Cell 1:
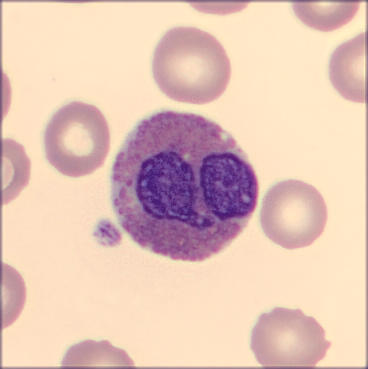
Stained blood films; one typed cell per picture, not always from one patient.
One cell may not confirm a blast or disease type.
Eosinophil.
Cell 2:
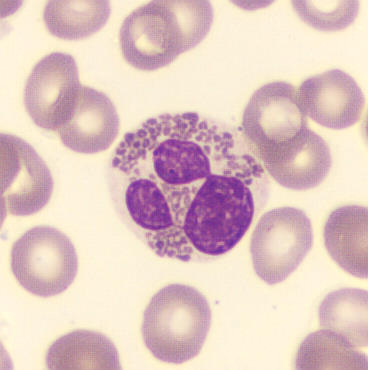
Eosinophil.
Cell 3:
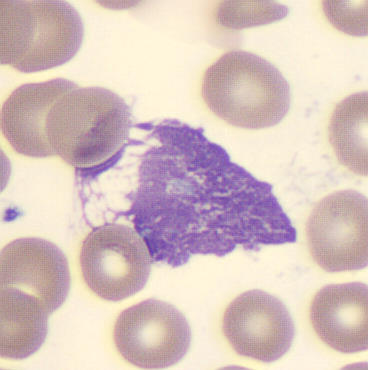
Lysed cell.